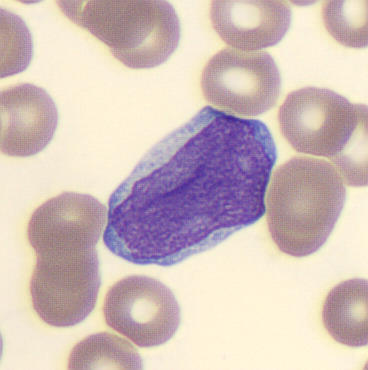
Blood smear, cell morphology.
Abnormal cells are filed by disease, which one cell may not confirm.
Cell type: undifferentiated blast.